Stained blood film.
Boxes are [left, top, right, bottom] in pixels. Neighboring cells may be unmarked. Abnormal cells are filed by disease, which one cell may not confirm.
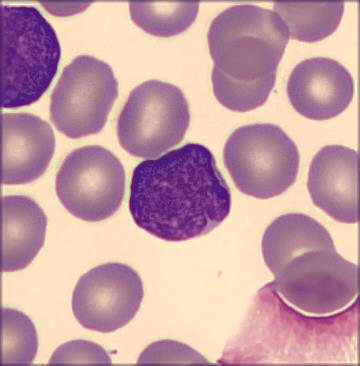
Follicular lymphoma cell: [126, 140, 231, 243]
Neutrophil: [259, 243, 360, 366]